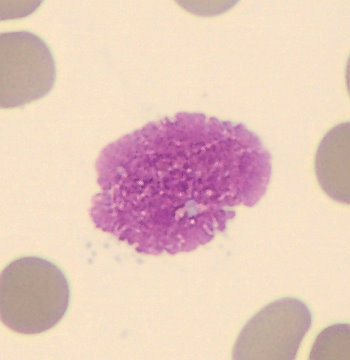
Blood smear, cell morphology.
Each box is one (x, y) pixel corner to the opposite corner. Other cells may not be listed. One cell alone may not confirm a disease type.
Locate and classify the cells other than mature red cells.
Lysed cell: (88, 108) to (273, 261)